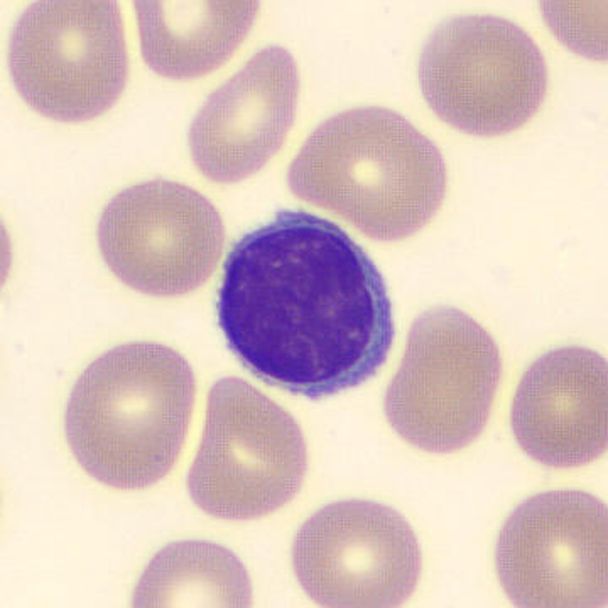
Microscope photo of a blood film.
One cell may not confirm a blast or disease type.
Lymphocyte.